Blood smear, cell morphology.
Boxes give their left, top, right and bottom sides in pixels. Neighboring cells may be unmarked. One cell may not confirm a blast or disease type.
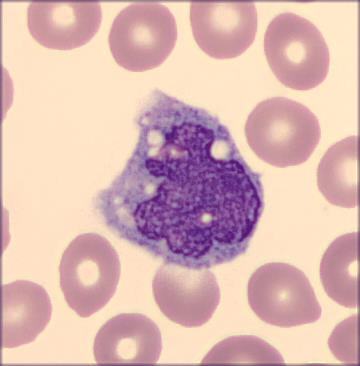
left=95, top=91, right=266, bottom=272: monocyte